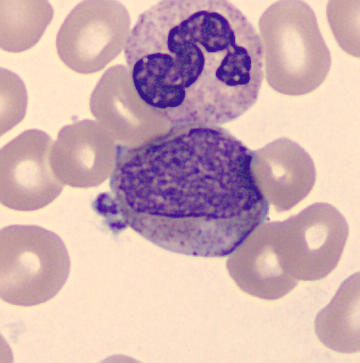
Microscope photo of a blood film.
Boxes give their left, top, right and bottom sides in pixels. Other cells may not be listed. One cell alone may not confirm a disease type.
left=87, top=2, right=279, bottom=113: neutrophil
left=94, top=118, right=255, bottom=256: myelocyte